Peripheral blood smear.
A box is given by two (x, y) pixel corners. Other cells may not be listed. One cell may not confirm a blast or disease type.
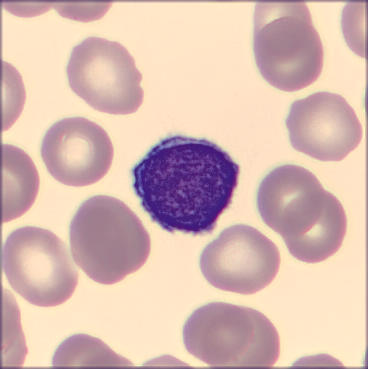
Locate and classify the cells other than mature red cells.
Lymphoblast: (129, 132)-(240, 236)